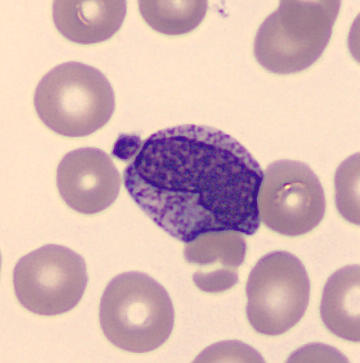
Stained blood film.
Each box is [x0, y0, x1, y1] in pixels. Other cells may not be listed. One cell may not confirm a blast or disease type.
[121, 121, 262, 261]: metamyelocyte